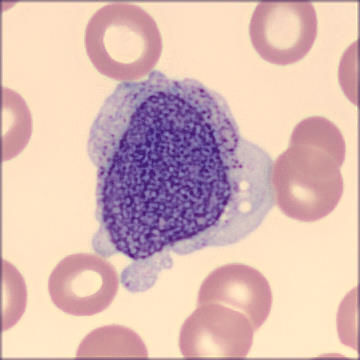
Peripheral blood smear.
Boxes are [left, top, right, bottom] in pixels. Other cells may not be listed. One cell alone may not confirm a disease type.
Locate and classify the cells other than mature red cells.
Monoblast: [85, 65, 259, 279]